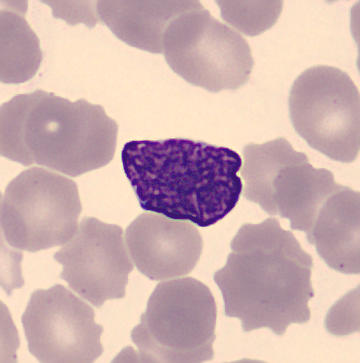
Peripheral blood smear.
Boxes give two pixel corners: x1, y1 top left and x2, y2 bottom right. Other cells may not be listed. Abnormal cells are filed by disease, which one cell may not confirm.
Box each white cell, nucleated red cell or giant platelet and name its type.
Follicular lymphoma cell: x1=121 y1=133 x2=243 y2=228